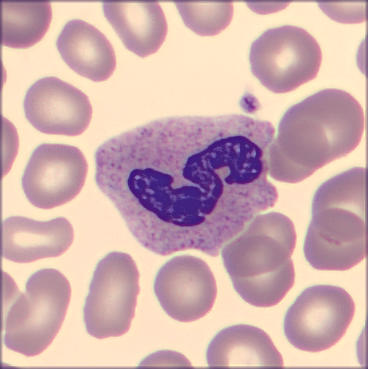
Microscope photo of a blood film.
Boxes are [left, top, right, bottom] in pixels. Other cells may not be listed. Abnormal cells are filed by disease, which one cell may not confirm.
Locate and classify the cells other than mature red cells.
Neutrophil: [91, 113, 278, 260]